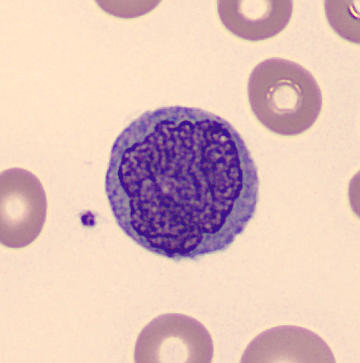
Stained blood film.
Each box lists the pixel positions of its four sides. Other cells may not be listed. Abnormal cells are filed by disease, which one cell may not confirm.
left=103, top=103, right=260, bottom=262: monoblast